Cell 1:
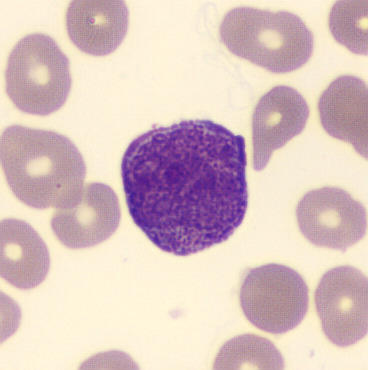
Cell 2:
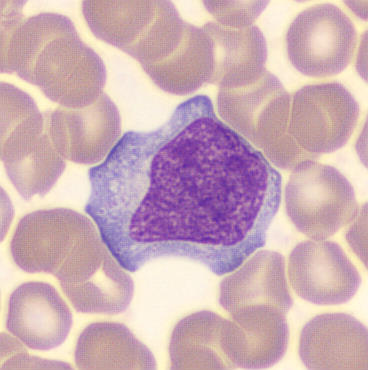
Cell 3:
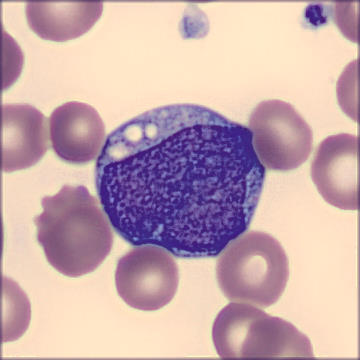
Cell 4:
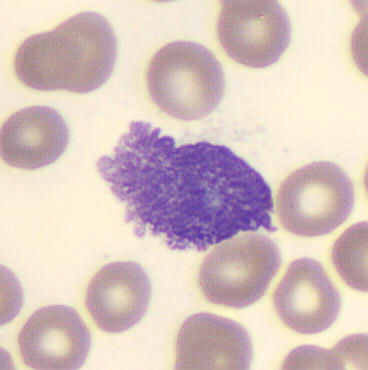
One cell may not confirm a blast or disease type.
Stained blood films; one typed cell per picture, not always from one patient.
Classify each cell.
Cell 1: acute promyelocytic leukemia (AML-M3) cell
Cell 2: hyperbasophilic/activated lymphocyte
Cell 3: acute promyelocytic leukemia (AML-M3) cell
Cell 4: lysed cell